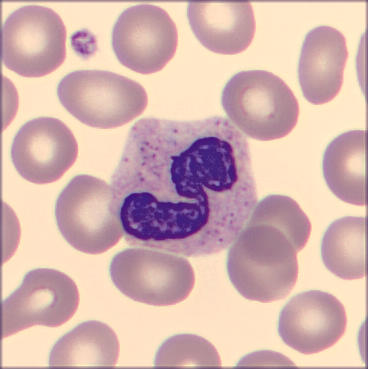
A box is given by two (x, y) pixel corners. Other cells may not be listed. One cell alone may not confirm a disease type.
Blood smear, cell morphology.
Neutrophil: (108, 114)-(257, 260)